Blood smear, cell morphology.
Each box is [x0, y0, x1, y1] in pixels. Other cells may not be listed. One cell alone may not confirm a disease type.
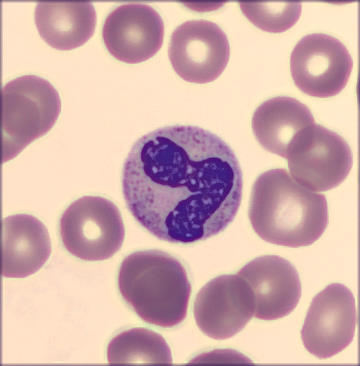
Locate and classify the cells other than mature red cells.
Neutrophil: [120, 122, 244, 246]